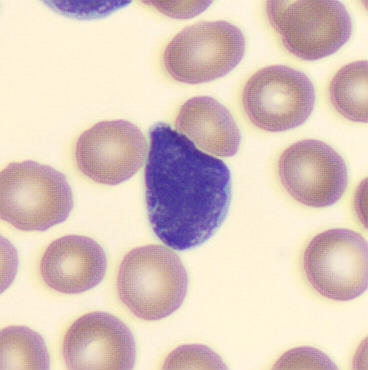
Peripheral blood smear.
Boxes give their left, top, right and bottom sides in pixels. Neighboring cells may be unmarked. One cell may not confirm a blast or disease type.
left=141, top=119, right=237, bottom=253: lymphoblast